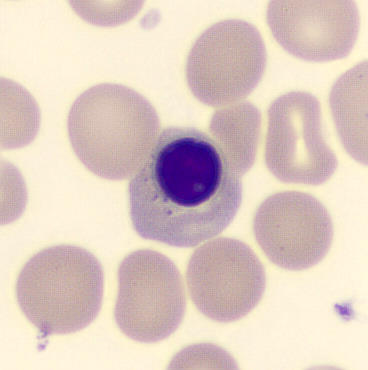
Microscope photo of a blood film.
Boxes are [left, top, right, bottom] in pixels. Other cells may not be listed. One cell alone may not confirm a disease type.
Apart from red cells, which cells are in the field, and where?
Erythroblast: [127, 125, 243, 248]